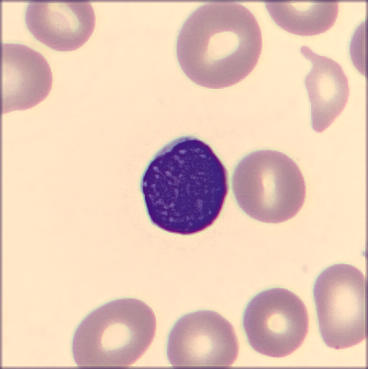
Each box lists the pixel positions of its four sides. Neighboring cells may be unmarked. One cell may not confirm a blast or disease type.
Stained blood film.
Lymphoblast: left=138, top=135, right=228, bottom=235